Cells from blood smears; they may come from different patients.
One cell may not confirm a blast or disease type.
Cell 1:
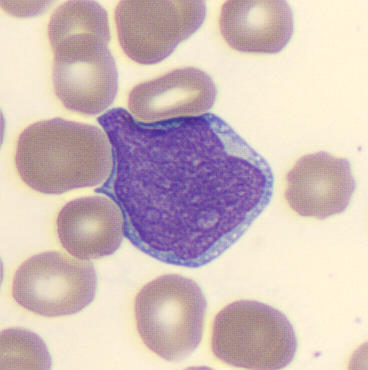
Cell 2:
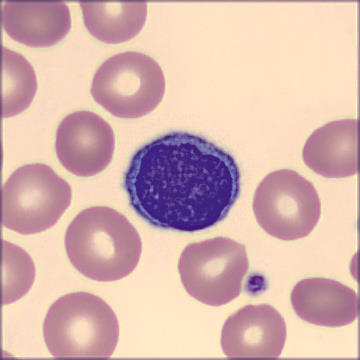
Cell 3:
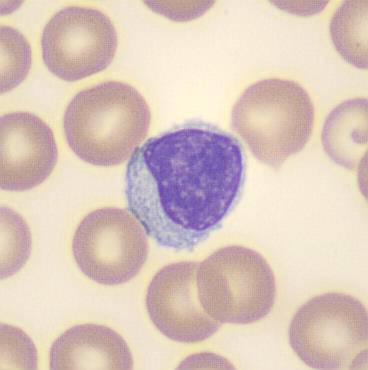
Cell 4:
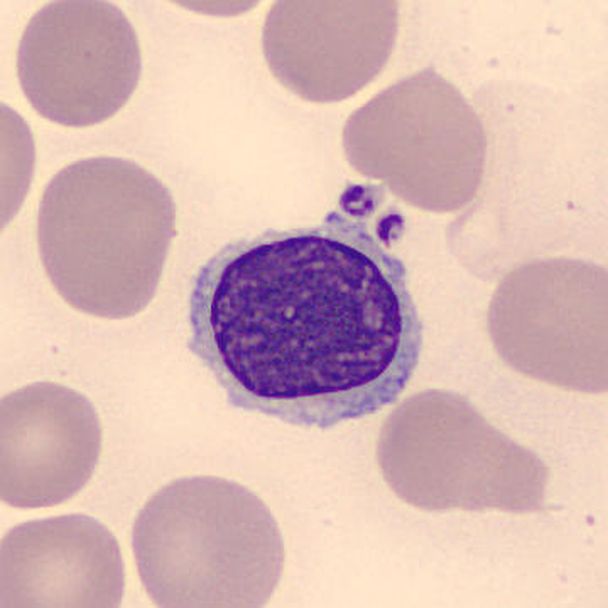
Cell 1: undifferentiated blast
Cell 2: lymphocyte
Cell 3: chronic lymphocytic leukemia cell
Cell 4: marginal zone lymphoma cell